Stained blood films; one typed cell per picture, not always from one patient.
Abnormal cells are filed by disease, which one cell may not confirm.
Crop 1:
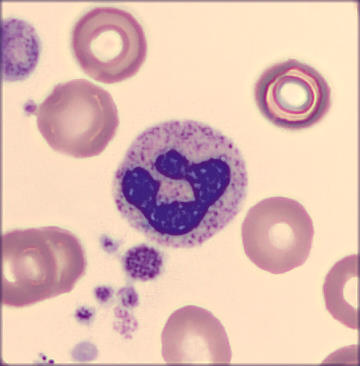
Neutrophil.
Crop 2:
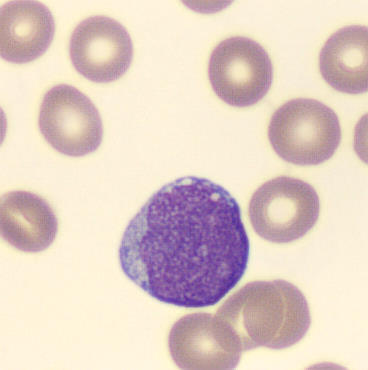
Undifferentiated blast.